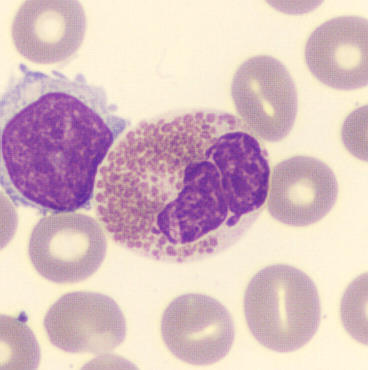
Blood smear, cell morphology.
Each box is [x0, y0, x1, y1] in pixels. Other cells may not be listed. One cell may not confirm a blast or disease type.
Eosinophil: [95, 105, 270, 266]